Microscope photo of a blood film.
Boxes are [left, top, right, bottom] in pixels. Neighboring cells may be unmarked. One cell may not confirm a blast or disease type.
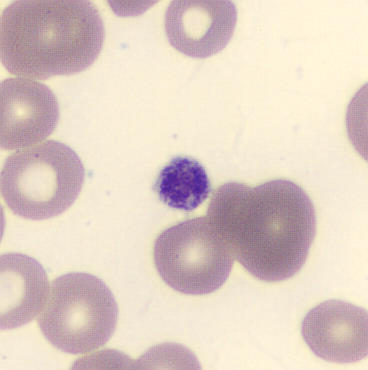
Giant platelet: [142, 140, 217, 217]